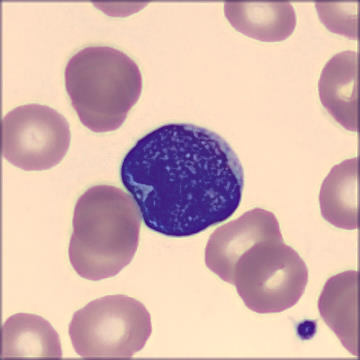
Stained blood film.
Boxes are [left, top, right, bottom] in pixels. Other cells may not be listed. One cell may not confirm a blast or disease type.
Undifferentiated blast: [120, 119, 246, 237]